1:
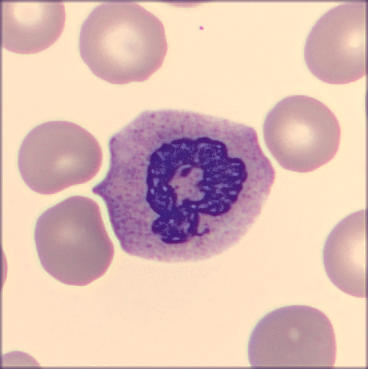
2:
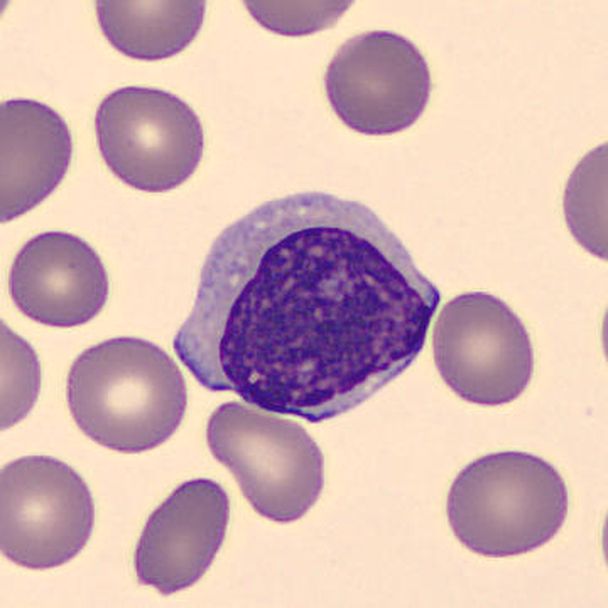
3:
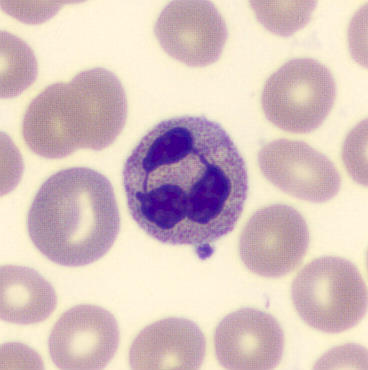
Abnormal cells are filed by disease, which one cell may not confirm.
Cells from blood smears; they may come from different patients.
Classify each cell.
1: neutrophil
2: marginal zone lymphoma cell
3: neutrophil